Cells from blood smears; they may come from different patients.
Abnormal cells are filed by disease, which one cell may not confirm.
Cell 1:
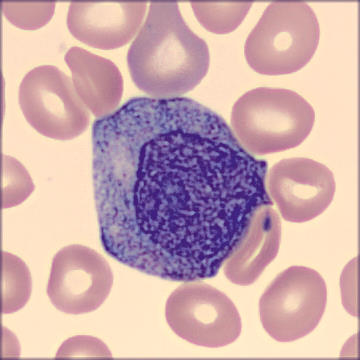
Promyelocyte.
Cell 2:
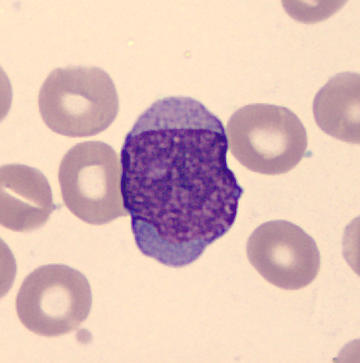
Myeloblast.